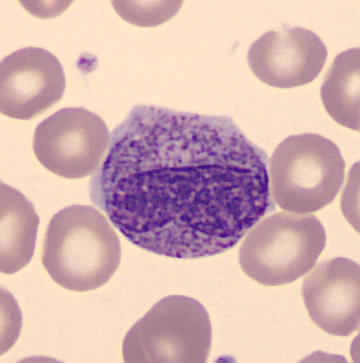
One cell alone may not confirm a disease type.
Stained blood film.
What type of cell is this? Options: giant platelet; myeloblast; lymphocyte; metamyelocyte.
The cell is a metamyelocyte.